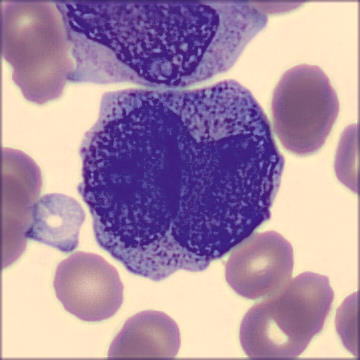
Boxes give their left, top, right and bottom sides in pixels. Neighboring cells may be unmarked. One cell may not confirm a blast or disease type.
Blood smear, cell morphology.
Acute promyelocytic leukemia (AML-M3) cell: left=79, top=76, right=282, bottom=279